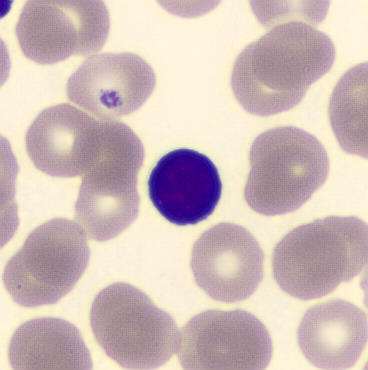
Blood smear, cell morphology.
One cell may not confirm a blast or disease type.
Chronic lymphocytic leukemia cell.